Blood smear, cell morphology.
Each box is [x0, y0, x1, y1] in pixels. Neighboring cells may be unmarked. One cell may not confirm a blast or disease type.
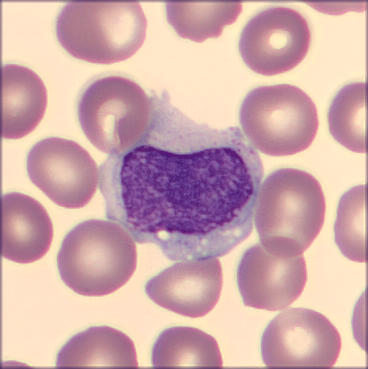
[101, 99, 264, 263]: monocyte